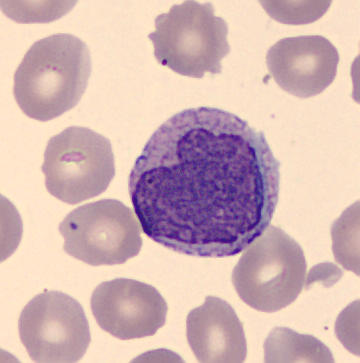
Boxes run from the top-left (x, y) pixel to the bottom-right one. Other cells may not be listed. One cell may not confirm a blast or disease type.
Blood smear, cell morphology.
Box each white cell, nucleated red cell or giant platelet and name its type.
Acute promyelocytic leukemia (AML-M3) cell: (126, 106) to (281, 259)